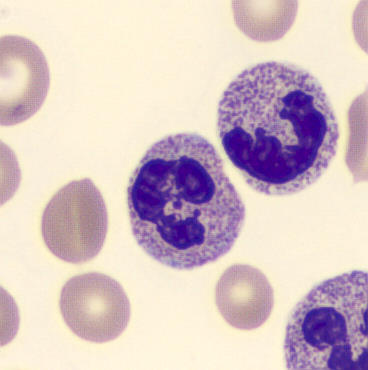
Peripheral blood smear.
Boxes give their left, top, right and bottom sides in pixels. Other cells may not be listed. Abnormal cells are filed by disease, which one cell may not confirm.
3 cells are marked: neutrophil (3).
Neutrophil: left=124, top=128, right=247, bottom=270
Neutrophil: left=214, top=58, right=341, bottom=197
Neutrophil: left=267, top=251, right=368, bottom=362